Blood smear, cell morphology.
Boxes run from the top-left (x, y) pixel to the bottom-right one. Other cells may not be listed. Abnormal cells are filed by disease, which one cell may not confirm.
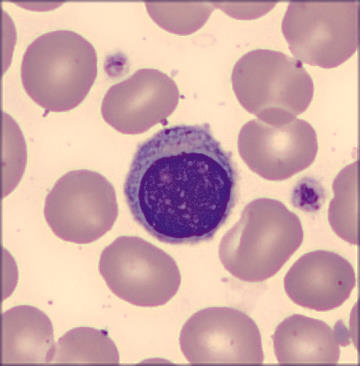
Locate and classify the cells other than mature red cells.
Large granular lymphocyte: (123, 124) to (237, 245)